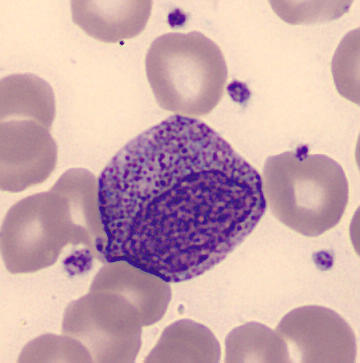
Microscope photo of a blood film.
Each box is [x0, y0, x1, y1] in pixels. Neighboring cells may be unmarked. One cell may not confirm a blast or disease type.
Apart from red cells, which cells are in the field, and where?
Promyelocyte: [91, 113, 266, 284]